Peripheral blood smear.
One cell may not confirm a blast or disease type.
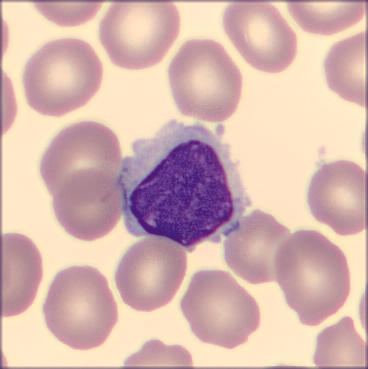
Cell type: lymphocyte.